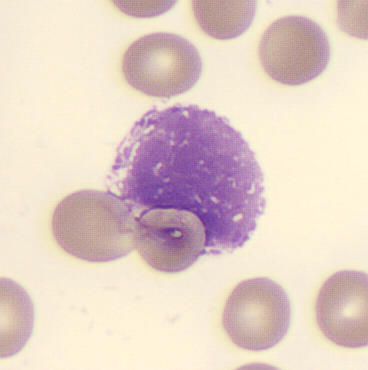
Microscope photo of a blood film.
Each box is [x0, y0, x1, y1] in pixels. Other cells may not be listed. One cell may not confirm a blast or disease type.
Lysed cell: [101, 98, 270, 275]